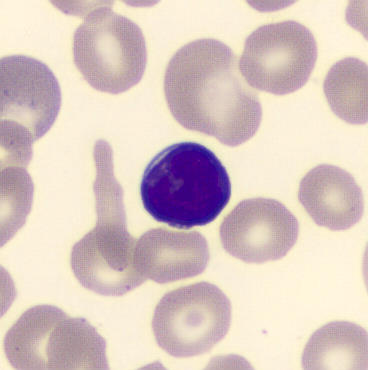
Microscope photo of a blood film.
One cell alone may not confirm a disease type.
Cell type: chronic lymphocytic leukemia cell.